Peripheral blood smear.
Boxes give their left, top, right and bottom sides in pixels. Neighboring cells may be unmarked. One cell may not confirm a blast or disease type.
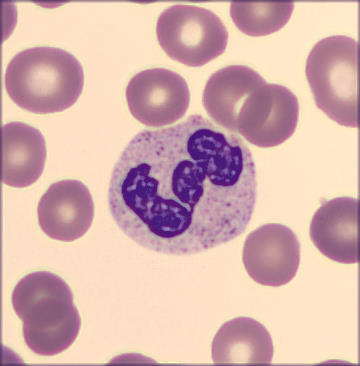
left=106, top=114, right=259, bottom=259: neutrophil